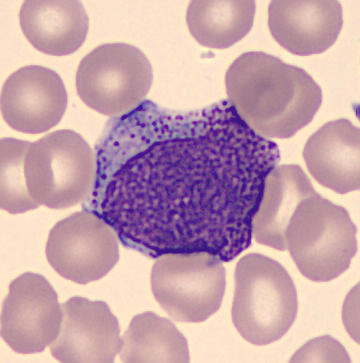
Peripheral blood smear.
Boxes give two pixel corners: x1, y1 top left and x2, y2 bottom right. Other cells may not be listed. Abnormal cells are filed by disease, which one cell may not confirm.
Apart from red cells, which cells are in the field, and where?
Promyelocyte: x1=89 y1=96 x2=280 y2=270